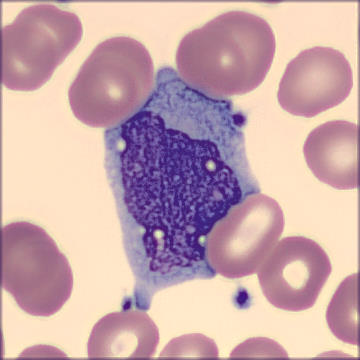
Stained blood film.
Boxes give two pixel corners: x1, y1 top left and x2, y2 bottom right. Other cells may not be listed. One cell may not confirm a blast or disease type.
Monocyte: x1=104 y1=65 x2=260 y2=287